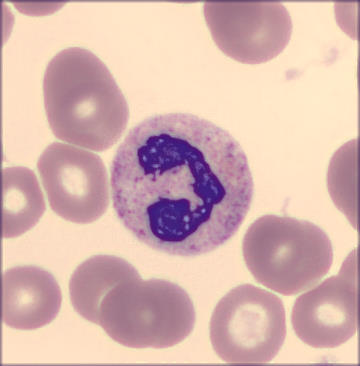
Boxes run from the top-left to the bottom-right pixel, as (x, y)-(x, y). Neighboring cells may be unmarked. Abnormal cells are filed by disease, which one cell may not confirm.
Peripheral blood smear.
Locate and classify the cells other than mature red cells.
Neutrophil: (109, 112)-(253, 259)